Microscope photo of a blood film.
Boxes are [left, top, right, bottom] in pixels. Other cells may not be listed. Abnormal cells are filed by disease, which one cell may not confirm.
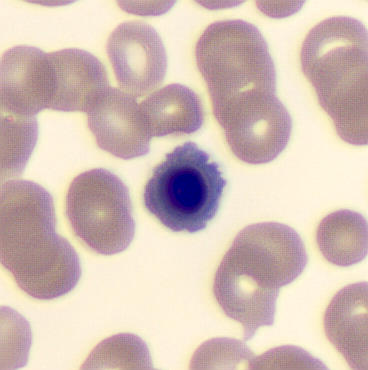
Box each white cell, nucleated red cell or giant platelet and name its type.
Erythroblast: [143, 140, 228, 236]